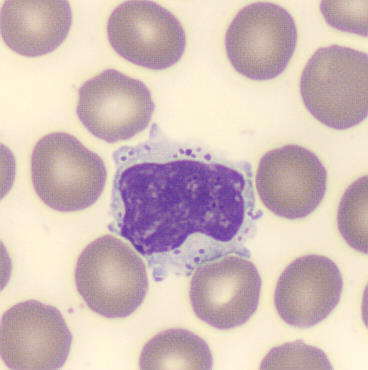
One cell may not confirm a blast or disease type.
Microscope photo of a blood film.
This is a large granular lymphocyte.